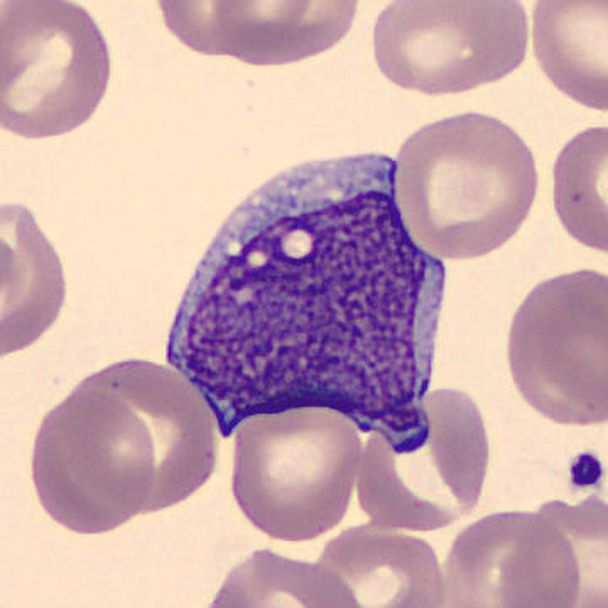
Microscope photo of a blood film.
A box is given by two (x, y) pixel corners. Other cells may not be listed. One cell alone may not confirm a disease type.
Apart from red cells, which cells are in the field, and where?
Myeloblast: (165, 150)-(445, 445)